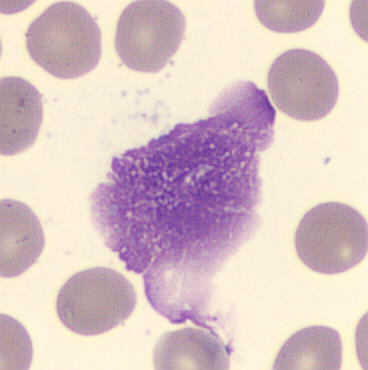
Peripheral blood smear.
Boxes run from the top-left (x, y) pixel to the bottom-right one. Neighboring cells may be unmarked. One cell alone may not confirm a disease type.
Lysed cell: (88, 99) to (271, 281)